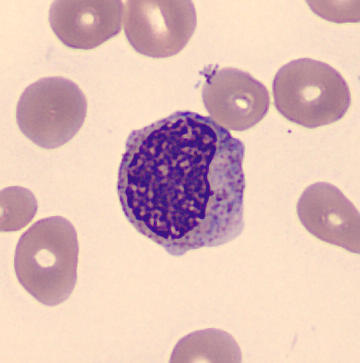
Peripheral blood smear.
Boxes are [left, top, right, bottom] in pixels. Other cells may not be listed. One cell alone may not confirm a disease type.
Myelocyte: [114, 108, 249, 256]